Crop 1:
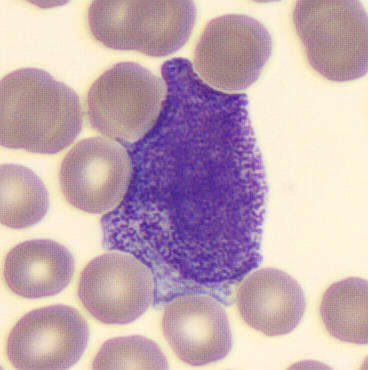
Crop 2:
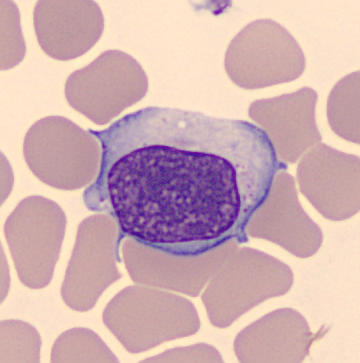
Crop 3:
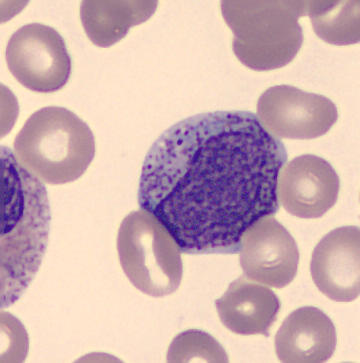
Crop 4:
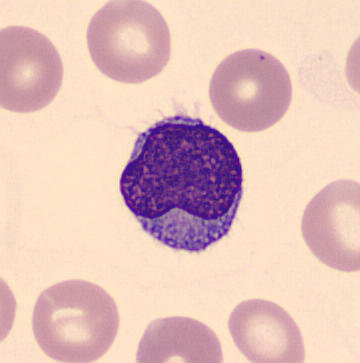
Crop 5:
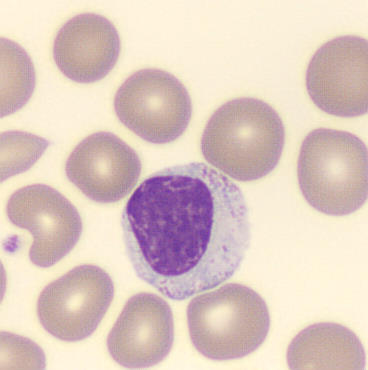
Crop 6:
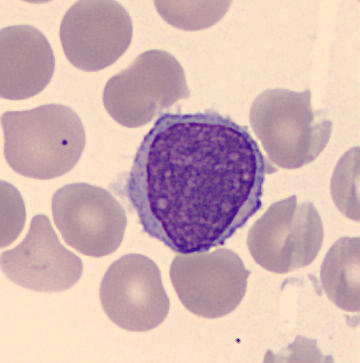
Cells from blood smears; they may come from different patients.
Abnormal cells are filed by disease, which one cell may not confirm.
Crop 1: promyelocyte
Crop 2: hyperbasophilic/activated lymphocyte
Crop 3: promyelocyte
Crop 4: marginal zone lymphoma cell
Crop 5: large granular lymphocyte
Crop 6: mantle cell lymphoma cell